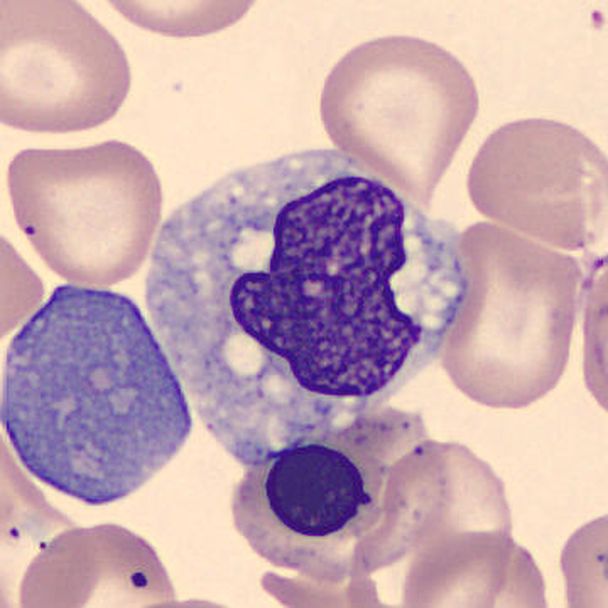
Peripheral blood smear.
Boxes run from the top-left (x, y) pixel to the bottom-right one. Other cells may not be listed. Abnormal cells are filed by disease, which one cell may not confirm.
Monocyte: (118, 152) to (462, 444)
Erythroblast: (234, 398) to (440, 591)